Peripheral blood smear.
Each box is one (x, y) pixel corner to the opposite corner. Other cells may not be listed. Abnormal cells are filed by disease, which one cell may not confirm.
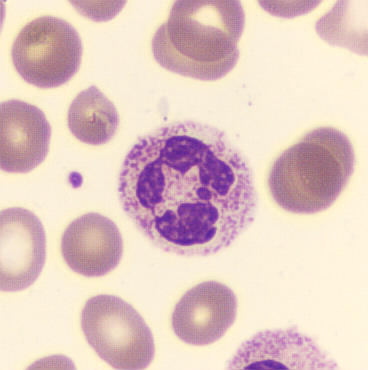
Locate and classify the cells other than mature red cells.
Neutrophil: (105, 103) to (268, 270)